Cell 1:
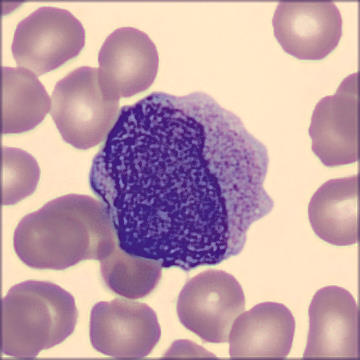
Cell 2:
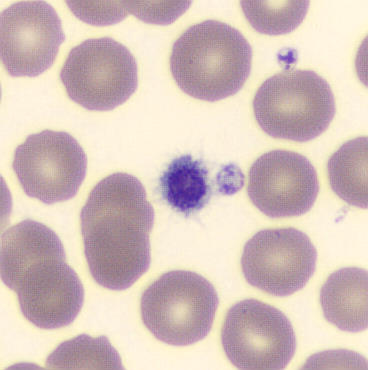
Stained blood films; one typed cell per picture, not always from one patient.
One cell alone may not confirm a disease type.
Cell 1: acute promyelocytic leukemia (AML-M3) cell
Cell 2: giant platelet